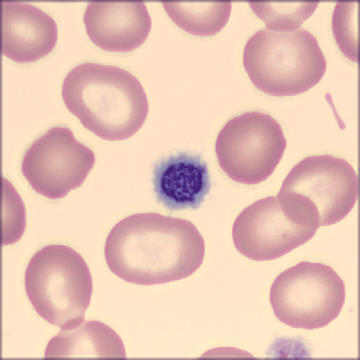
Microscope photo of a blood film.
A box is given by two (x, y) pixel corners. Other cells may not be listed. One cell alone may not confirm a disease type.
Giant platelet: (150, 152)-(211, 211)